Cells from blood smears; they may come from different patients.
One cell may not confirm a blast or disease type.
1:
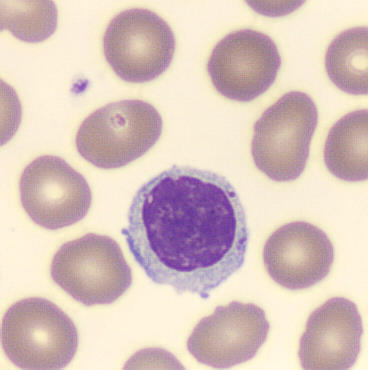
Large granular lymphocyte.
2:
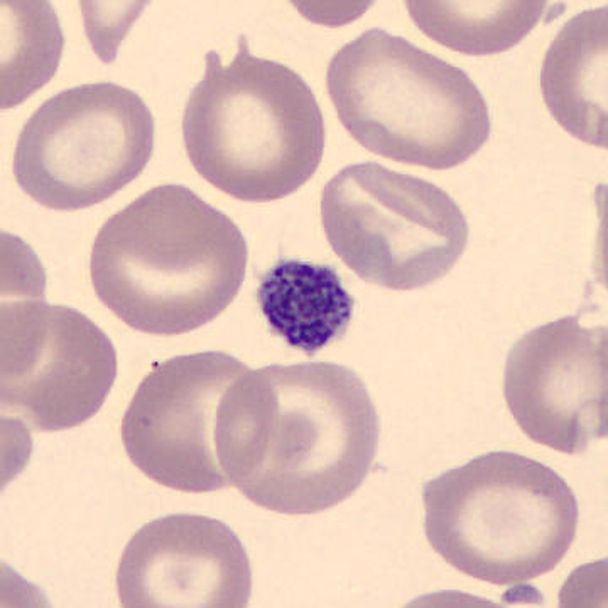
Giant platelet.
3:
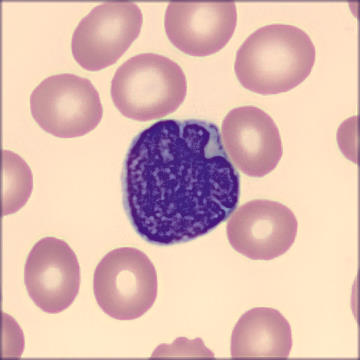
Undifferentiated blast.
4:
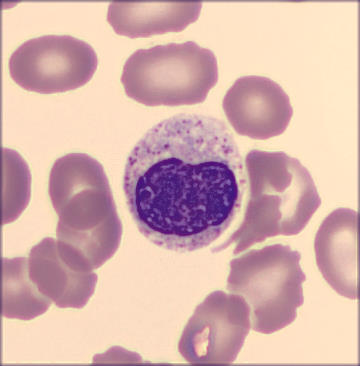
Metamyelocyte.